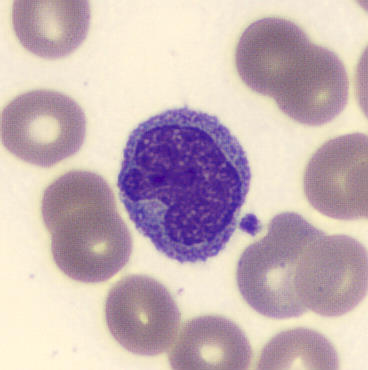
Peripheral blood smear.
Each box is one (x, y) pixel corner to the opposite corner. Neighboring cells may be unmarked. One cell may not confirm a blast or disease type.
Monocyte: (115, 106) to (254, 265)